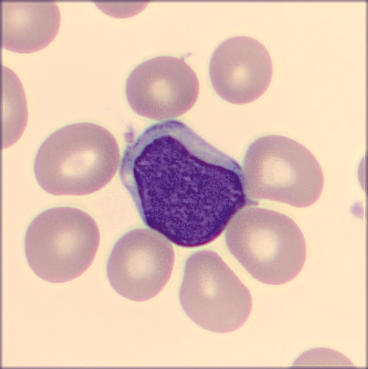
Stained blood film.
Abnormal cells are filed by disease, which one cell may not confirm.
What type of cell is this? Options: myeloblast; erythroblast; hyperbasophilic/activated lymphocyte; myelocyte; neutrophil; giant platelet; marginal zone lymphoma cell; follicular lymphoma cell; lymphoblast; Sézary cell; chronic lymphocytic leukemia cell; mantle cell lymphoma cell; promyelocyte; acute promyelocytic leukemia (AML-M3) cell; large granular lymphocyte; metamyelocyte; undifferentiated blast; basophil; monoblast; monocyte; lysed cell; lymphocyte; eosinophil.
Chronic lymphocytic leukemia cell.